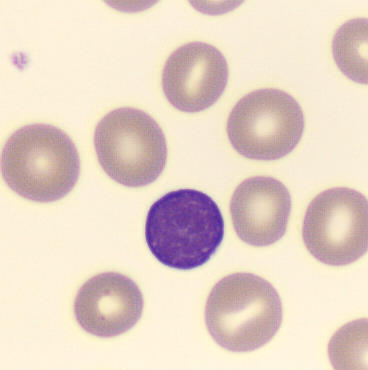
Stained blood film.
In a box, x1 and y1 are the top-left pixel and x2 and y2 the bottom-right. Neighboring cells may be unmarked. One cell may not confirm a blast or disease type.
Follicular lymphoma cell: x1=143 y1=185 x2=225 y2=271